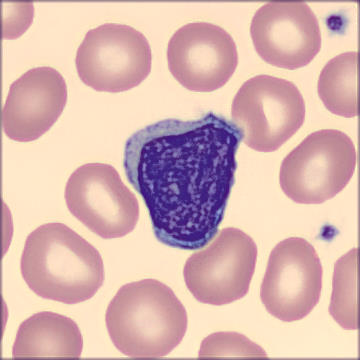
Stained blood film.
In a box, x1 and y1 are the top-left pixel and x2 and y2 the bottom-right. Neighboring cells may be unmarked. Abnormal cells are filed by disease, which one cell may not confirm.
x1=124 y1=111 x2=241 y2=251: chronic lymphocytic leukemia cell